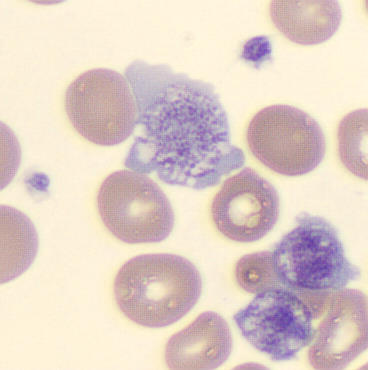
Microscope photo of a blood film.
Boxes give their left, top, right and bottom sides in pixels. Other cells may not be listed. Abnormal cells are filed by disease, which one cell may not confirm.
Giant platelet: left=122, top=63, right=242, bottom=193
Giant platelet: left=232, top=281, right=323, bottom=361